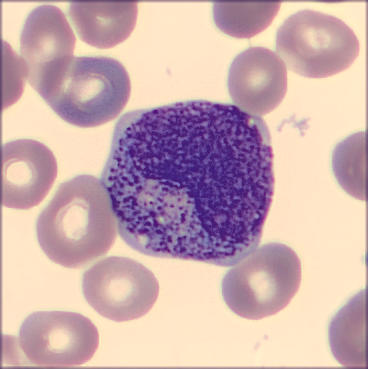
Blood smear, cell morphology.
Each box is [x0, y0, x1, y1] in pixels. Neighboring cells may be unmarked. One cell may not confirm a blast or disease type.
Myelocyte: [99, 96, 276, 267]